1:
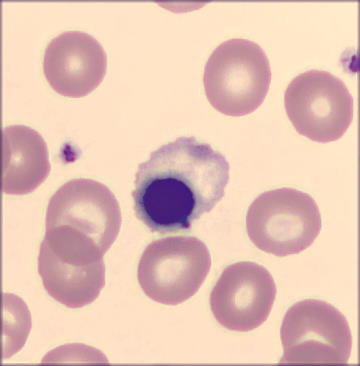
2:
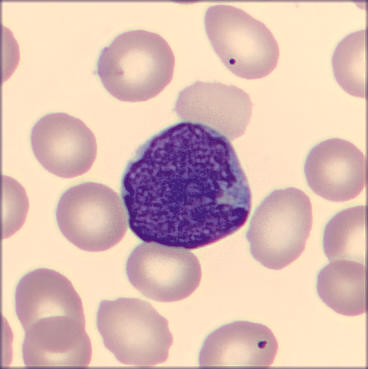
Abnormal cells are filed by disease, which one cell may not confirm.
Stained blood films; one typed cell per picture, not always from one patient.
1: erythroblast
2: lymphoblast